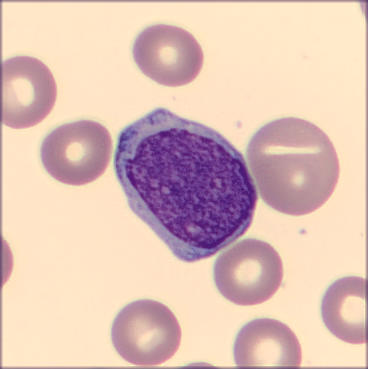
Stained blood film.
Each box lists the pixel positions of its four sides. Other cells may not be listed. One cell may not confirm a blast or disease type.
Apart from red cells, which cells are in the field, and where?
Undifferentiated blast: left=113, top=108, right=258, bottom=263